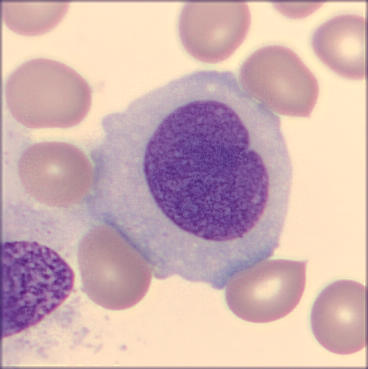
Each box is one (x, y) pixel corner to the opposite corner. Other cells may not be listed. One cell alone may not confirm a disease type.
Microscope photo of a blood film.
Monoblast: (88, 68) to (290, 288)